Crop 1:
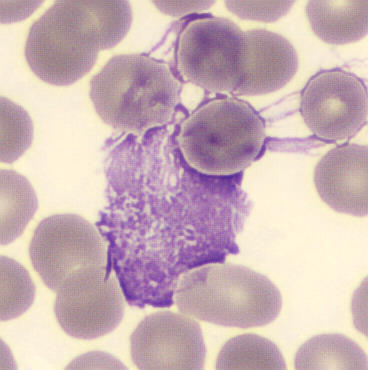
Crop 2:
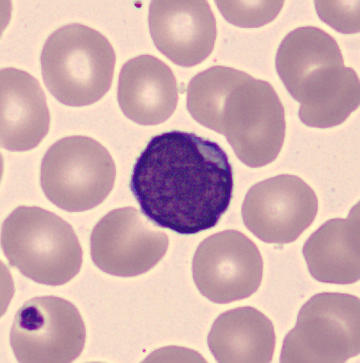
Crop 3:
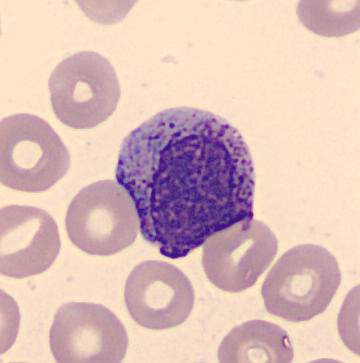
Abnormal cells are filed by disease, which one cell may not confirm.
Cells from blood smears; they may come from different patients.
Crop 1: lysed cell
Crop 2: Sézary cell
Crop 3: myelocyte